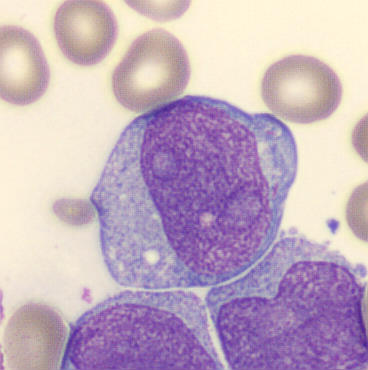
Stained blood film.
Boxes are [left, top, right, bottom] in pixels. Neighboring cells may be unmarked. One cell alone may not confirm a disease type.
[89, 89, 296, 287]: monoblast
[217, 244, 360, 367]: monoblast